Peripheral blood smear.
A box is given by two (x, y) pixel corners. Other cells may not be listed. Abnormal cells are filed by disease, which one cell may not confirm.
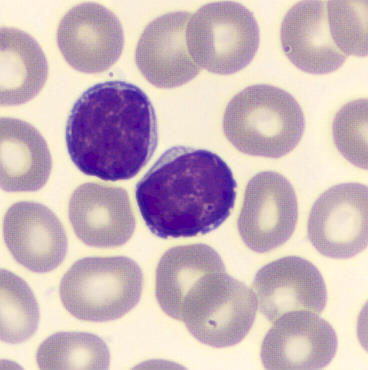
Chronic lymphocytic leukemia cell: (63, 78)-(159, 182)
Chronic lymphocytic leukemia cell: (136, 142)-(237, 240)